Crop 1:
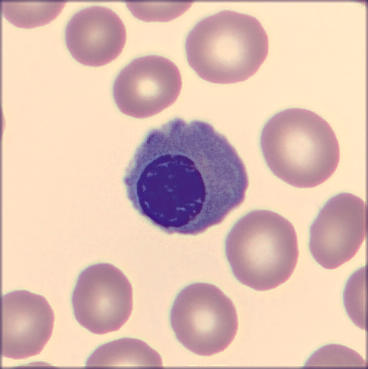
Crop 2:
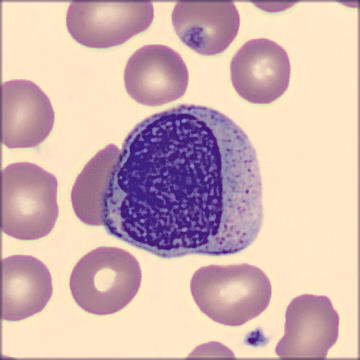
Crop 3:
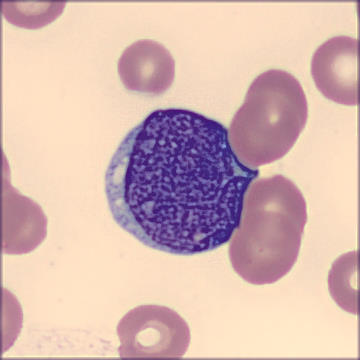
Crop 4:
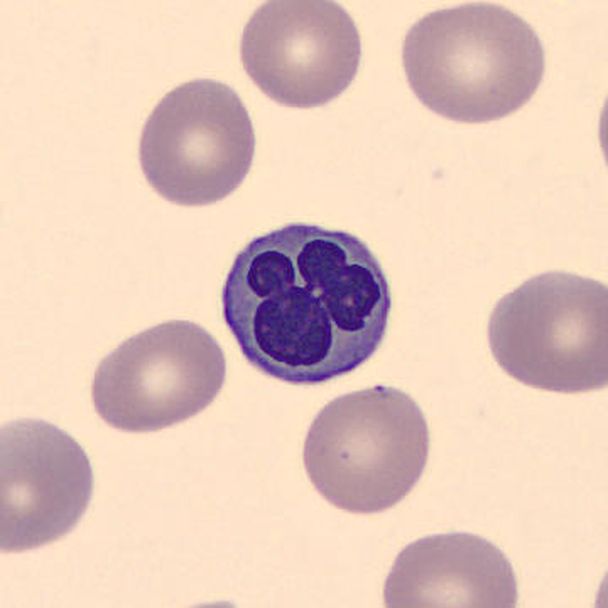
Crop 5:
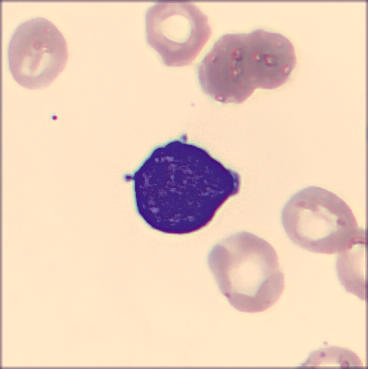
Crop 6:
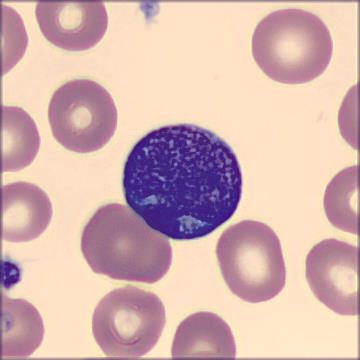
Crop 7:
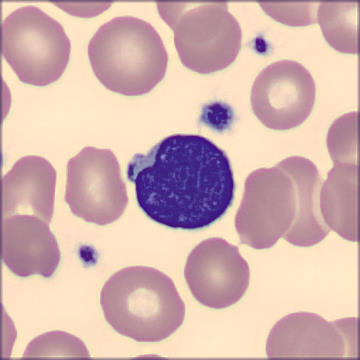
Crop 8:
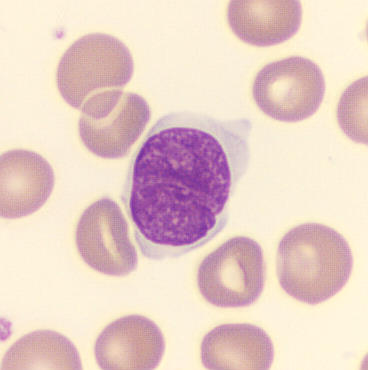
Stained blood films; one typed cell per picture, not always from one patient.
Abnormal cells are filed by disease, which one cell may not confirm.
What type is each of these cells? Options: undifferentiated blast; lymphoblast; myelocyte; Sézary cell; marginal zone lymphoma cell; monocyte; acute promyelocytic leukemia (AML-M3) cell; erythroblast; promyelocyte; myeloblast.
Crop 1: erythroblast
Crop 2: acute promyelocytic leukemia (AML-M3) cell
Crop 3: undifferentiated blast
Crop 4: erythroblast
Crop 5: lymphoblast
Crop 6: undifferentiated blast
Crop 7: Sézary cell
Crop 8: Sézary cell